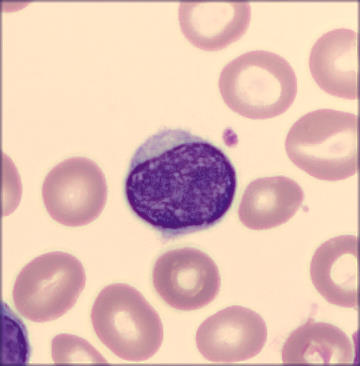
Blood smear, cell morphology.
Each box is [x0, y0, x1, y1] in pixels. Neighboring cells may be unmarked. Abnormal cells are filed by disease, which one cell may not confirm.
Chronic lymphocytic leukemia cell: [0, 295, 33, 365]
Chronic lymphocytic leukemia cell: [123, 125, 237, 237]